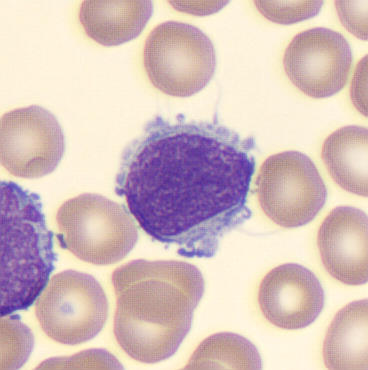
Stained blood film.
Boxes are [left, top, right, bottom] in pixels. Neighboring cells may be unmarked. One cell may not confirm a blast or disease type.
[0, 175, 59, 321]: mantle cell lymphoma cell
[113, 112, 260, 260]: mantle cell lymphoma cell